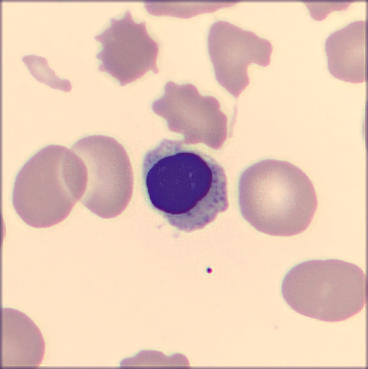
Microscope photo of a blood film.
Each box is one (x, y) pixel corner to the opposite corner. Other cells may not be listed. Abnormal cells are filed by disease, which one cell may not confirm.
(139, 143) to (229, 234): erythroblast